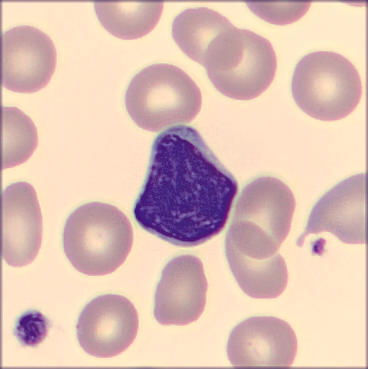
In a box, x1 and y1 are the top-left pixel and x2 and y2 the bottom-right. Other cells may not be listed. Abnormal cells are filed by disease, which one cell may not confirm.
Stained blood film.
Chronic lymphocytic leukemia cell: x1=131 y1=123 x2=238 y2=247